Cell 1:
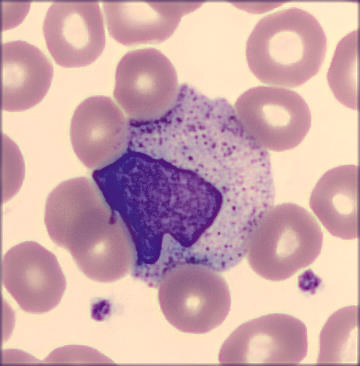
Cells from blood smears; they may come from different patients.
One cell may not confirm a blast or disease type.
Metamyelocyte.
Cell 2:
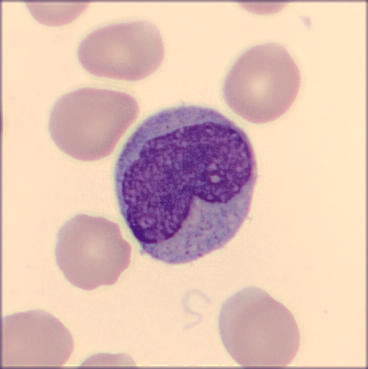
Monocyte.